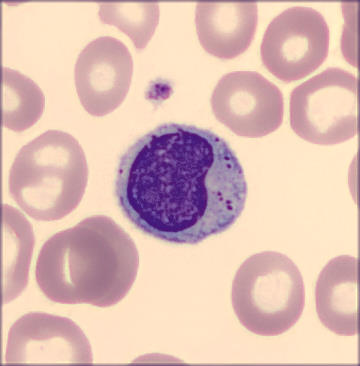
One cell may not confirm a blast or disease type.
Microscope photo of a blood film.
Classified as a large granular lymphocyte.